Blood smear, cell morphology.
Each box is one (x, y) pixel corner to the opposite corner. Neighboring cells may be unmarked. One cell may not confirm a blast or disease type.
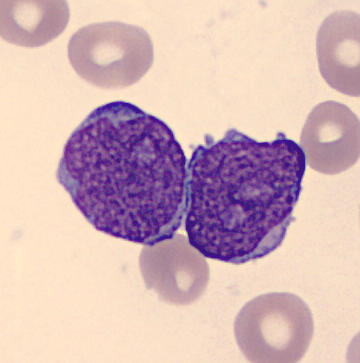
Lymphoblast: (53, 99) to (189, 246)
Lymphoblast: (180, 125) to (308, 265)